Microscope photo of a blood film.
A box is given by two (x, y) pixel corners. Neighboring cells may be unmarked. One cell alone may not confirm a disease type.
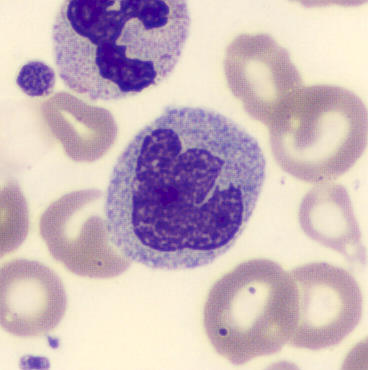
Monocyte: (103, 104)-(267, 272)